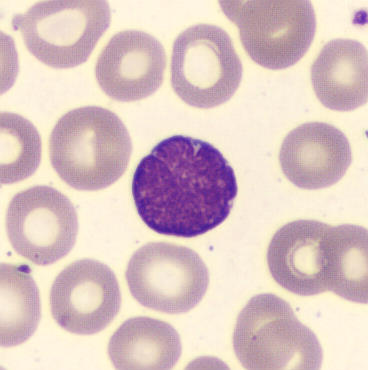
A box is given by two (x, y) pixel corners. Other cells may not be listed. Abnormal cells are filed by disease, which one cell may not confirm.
Stained blood film.
(129, 132)-(240, 240): mantle cell lymphoma cell